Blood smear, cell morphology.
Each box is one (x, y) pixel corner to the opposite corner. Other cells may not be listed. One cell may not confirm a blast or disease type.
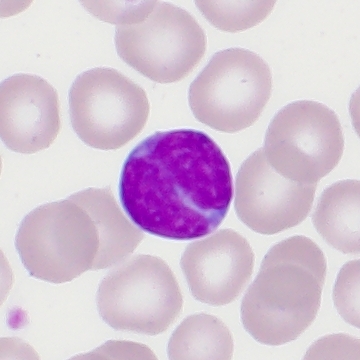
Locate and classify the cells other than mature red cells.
Follicular lymphoma cell: (116, 126) to (235, 242)